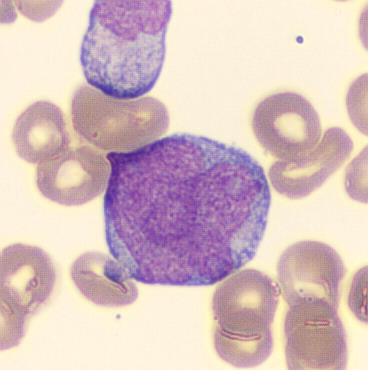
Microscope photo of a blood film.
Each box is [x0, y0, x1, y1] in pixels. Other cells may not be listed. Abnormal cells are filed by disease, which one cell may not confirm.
Acute promyelocytic leukemia (AML-M3) cell: [99, 127, 272, 290]